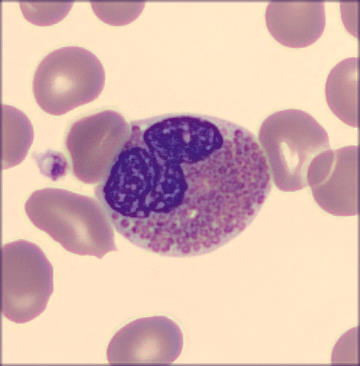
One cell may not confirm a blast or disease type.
Blood smear, cell morphology.
Eosinophil.